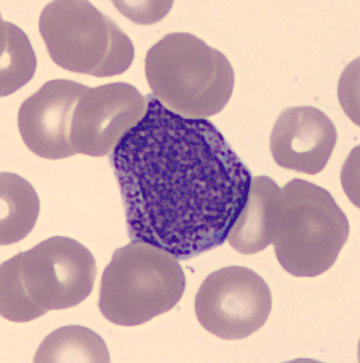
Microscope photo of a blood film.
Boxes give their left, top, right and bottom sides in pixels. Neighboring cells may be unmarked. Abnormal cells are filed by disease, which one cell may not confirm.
Promyelocyte: left=109, top=96, right=252, bottom=259